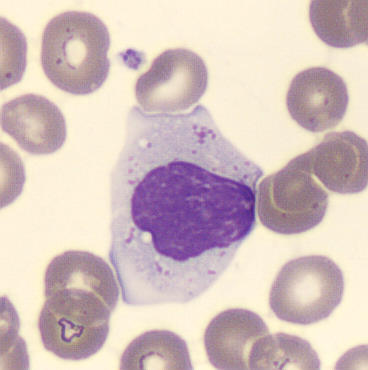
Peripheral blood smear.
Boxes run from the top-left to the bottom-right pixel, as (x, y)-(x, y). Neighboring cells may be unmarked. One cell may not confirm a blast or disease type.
Large granular lymphocyte: (105, 102)-(264, 307)